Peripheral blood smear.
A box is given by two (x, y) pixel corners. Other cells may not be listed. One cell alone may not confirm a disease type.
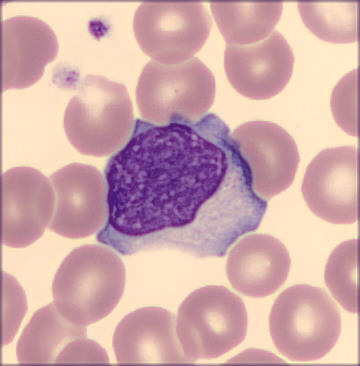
Hyperbasophilic/activated lymphocyte: (92, 111)-(265, 260)